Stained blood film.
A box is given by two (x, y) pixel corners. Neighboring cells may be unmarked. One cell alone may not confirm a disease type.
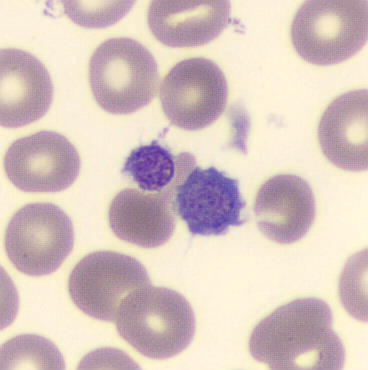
Giant platelet: (118, 141)-(178, 193)
Giant platelet: (172, 165)-(247, 237)